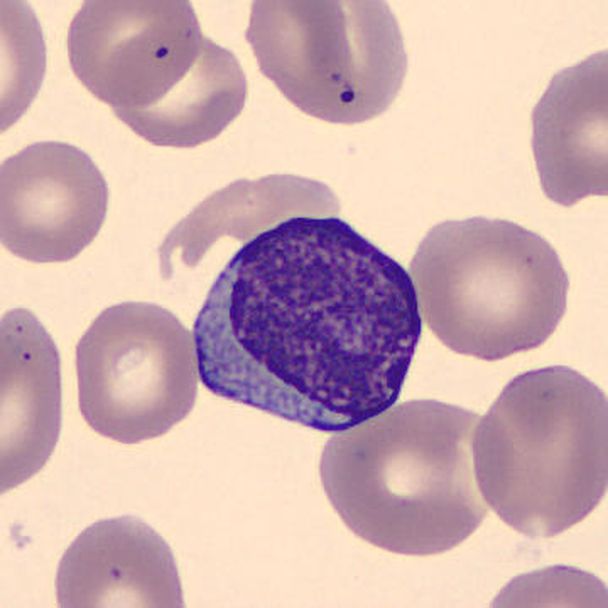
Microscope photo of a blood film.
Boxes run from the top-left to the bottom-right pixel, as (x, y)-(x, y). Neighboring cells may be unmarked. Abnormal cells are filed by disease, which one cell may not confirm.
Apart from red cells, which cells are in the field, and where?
Myeloblast: (193, 210)-(424, 434)